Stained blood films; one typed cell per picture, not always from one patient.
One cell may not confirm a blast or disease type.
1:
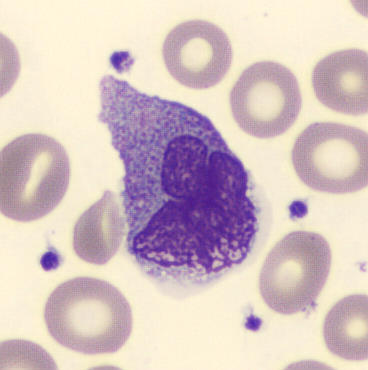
Monocyte.
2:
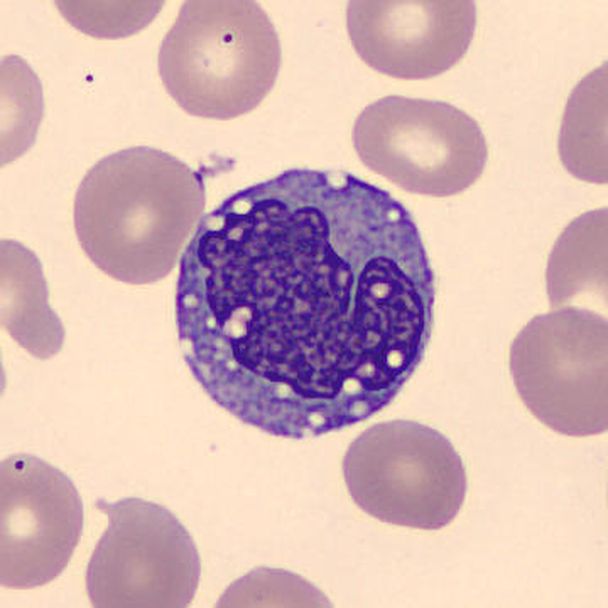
Monocyte.
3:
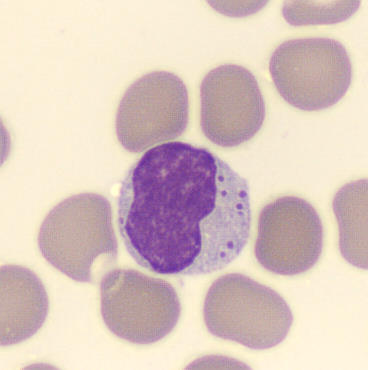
Large granular lymphocyte.